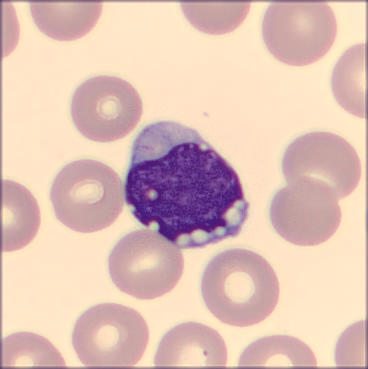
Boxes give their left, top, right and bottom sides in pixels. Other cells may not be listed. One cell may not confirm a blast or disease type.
Microscope photo of a blood film.
left=122, top=118, right=247, bottom=249: chronic lymphocytic leukemia cell